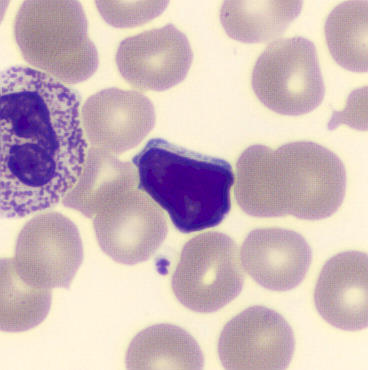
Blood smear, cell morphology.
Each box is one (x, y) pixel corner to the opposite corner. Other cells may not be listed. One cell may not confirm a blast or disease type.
Chronic lymphocytic leukemia cell: (132, 134) to (235, 232)